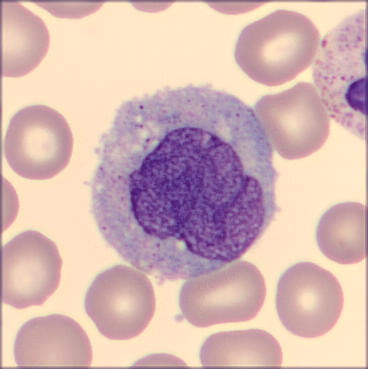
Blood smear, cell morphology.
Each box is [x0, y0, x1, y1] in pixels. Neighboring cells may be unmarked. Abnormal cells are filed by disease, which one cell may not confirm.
Monocyte: [88, 82, 275, 283]
Neutrophil: [301, 0, 368, 126]